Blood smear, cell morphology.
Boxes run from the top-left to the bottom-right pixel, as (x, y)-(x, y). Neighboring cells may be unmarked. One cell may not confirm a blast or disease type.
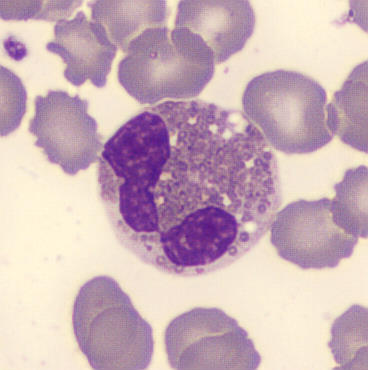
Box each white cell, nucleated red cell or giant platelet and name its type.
Eosinophil: (94, 96)-(283, 279)